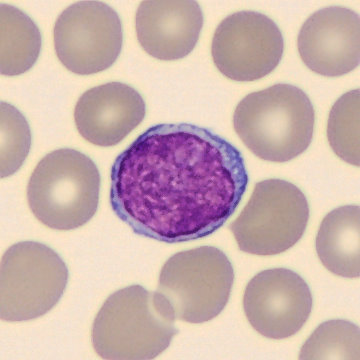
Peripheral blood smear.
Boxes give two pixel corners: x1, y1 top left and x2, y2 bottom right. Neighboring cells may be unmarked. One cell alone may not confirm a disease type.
Chronic lymphocytic leukemia cell: x1=105 y1=119 x2=250 y2=246